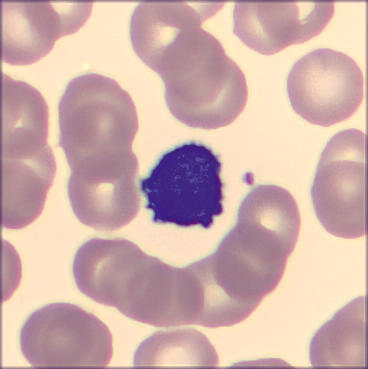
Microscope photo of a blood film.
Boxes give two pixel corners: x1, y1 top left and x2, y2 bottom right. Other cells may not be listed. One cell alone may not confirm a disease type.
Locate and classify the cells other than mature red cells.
Lymphocyte: x1=139 y1=138 x2=225 y2=230